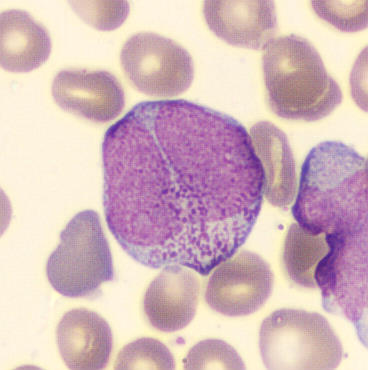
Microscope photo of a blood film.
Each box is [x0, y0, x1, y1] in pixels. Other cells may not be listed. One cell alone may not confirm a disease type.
Acute promyelocytic leukemia (AML-M3) cell: [95, 95, 268, 278]